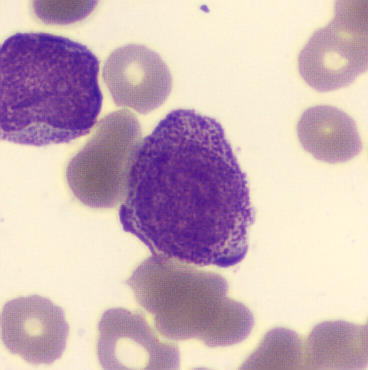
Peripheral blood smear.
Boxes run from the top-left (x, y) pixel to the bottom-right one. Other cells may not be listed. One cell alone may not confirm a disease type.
(0, 34) to (113, 145): lysed cell
(118, 106) to (259, 270): acute promyelocytic leukemia (AML-M3) cell